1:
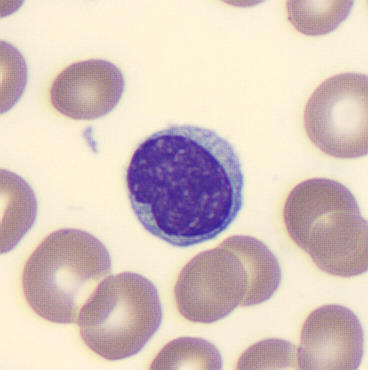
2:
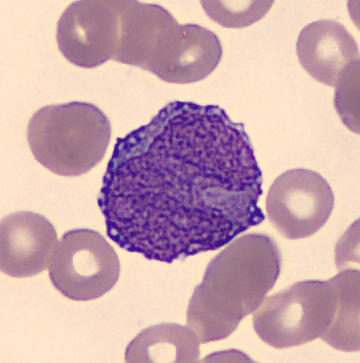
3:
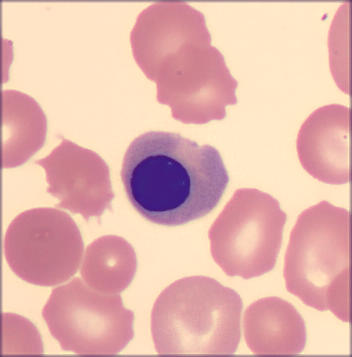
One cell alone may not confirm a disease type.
Stained blood films; one typed cell per picture, not always from one patient.
1: chronic lymphocytic leukemia cell
2: acute promyelocytic leukemia (AML-M3) cell
3: erythroblast